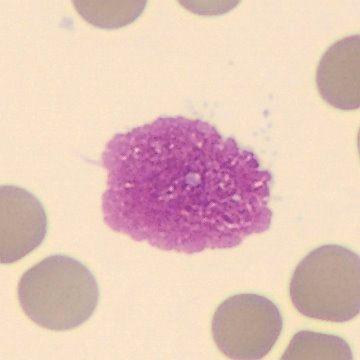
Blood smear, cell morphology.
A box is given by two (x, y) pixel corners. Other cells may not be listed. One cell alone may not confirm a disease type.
(99, 113)-(276, 256): lysed cell